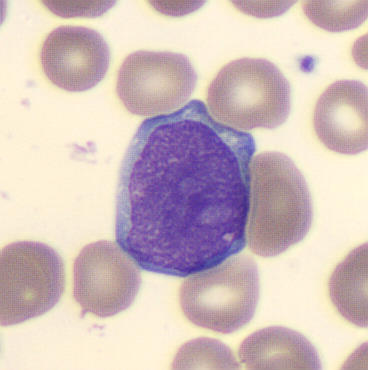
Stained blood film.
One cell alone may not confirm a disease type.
The cell is an undifferentiated blast.